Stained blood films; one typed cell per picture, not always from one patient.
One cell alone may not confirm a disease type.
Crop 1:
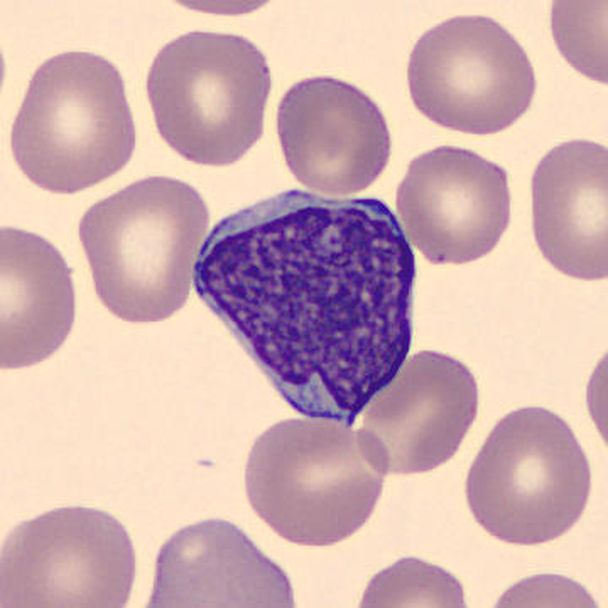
Lymphocyte.
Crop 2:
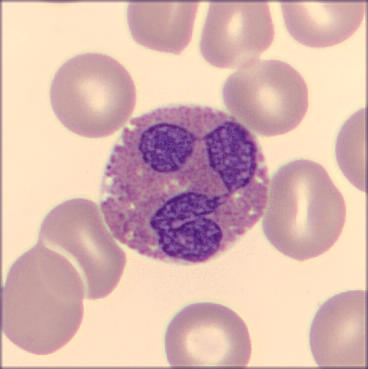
Eosinophil.
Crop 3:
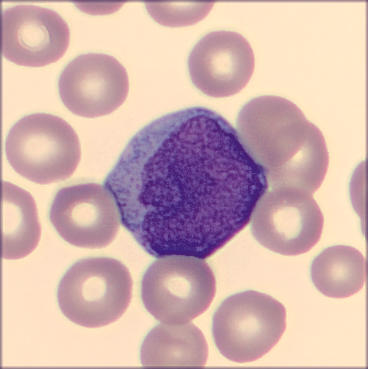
Myeloblast.
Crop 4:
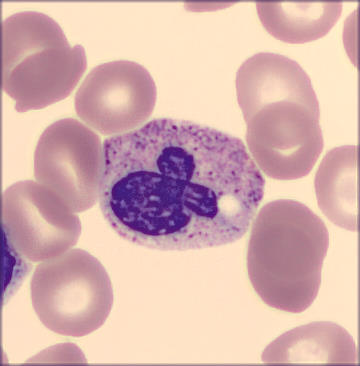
Neutrophil.
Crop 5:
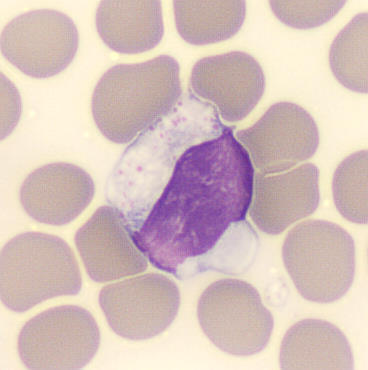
Large granular lymphocyte.
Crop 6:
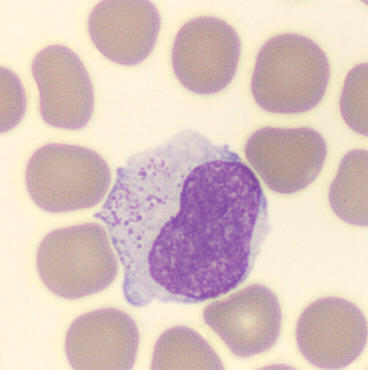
Large granular lymphocyte.
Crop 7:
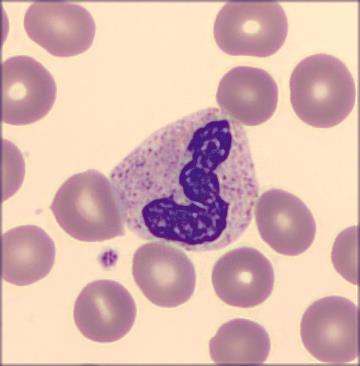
Neutrophil.
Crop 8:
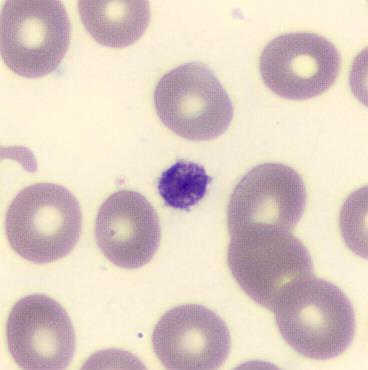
Giant platelet.